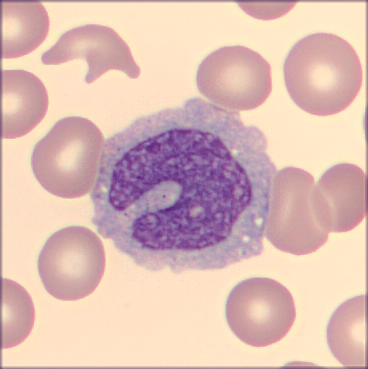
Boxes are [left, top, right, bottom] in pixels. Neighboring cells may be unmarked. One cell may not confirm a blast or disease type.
Stained blood film.
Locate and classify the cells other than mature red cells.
Monocyte: [90, 98, 272, 276]